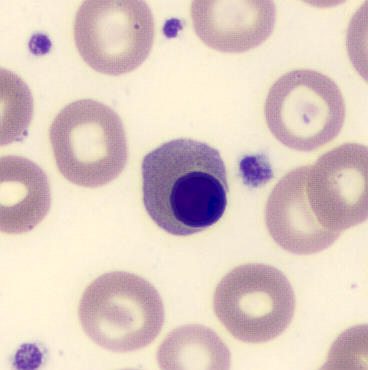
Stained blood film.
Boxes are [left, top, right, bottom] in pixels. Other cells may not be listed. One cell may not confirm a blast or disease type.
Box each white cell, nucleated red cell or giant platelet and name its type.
Erythroblast: [140, 136, 230, 237]